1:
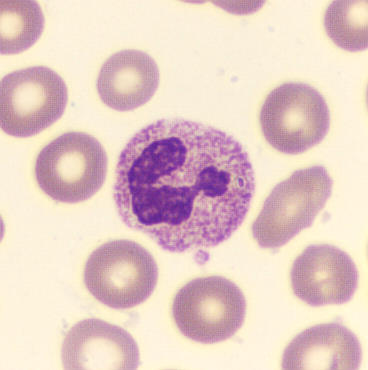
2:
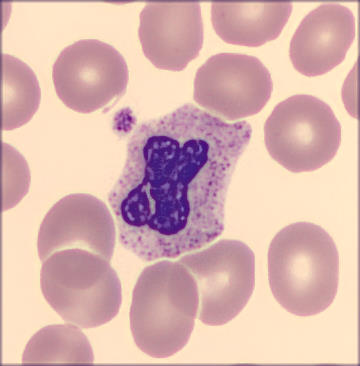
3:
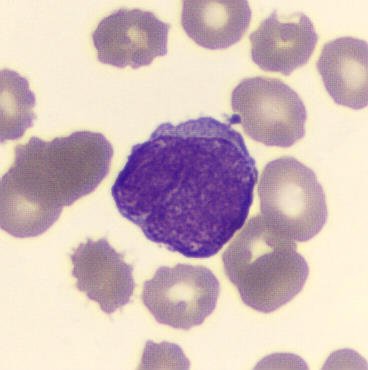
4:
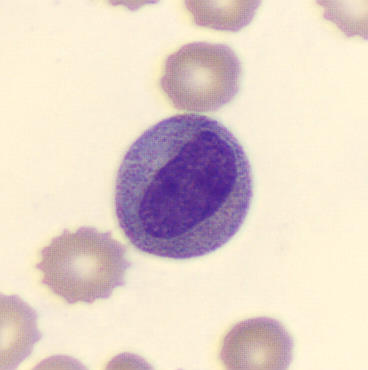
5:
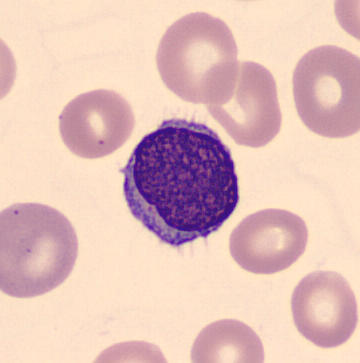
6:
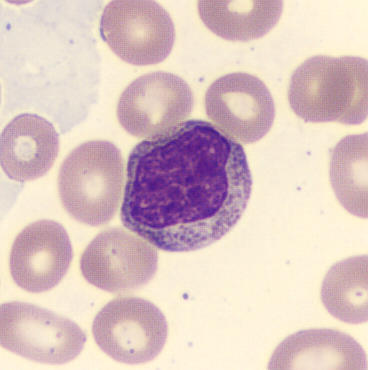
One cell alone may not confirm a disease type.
Stained blood films; one typed cell per picture, not always from one patient.
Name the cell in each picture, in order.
1: neutrophil
2: neutrophil
3: acute promyelocytic leukemia (AML-M3) cell
4: myelocyte
5: marginal zone lymphoma cell
6: myelocyte